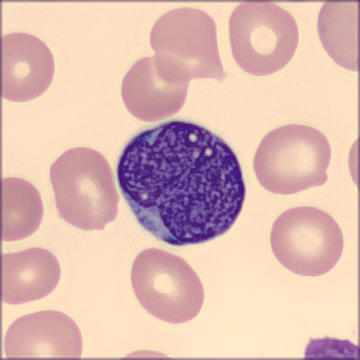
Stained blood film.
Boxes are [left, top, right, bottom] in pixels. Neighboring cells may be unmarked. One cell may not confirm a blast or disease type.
Undifferentiated blast: [115, 118, 248, 248]